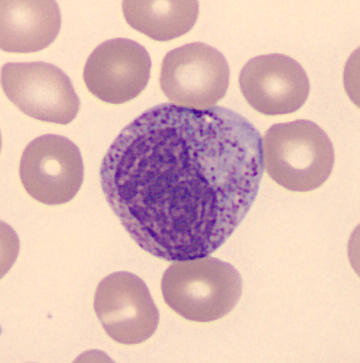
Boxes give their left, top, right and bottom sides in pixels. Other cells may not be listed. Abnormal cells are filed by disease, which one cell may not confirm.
Microscope photo of a blood film.
Promyelocyte: left=98, top=101, right=264, bottom=262